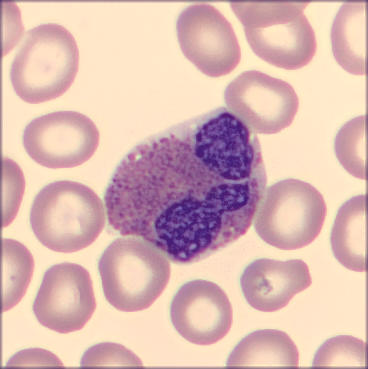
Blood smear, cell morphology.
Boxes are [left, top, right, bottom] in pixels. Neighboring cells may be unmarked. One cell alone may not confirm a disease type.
Eosinophil: [103, 108, 268, 265]